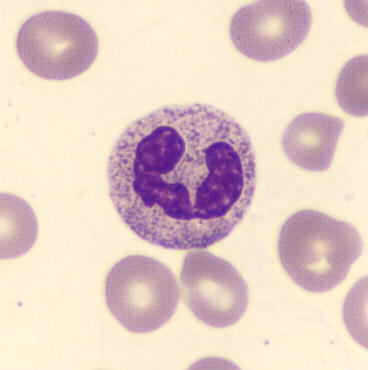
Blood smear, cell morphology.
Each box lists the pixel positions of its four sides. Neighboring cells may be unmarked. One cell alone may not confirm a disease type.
left=103, top=99, right=259, bottom=252: neutrophil